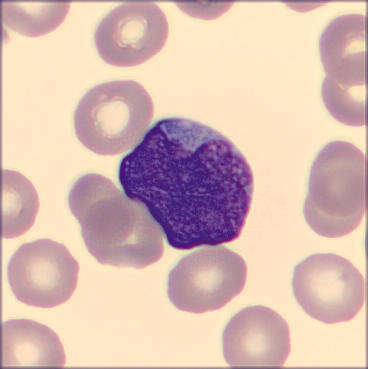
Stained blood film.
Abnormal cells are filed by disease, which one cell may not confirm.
Classified as a lymphoblast.